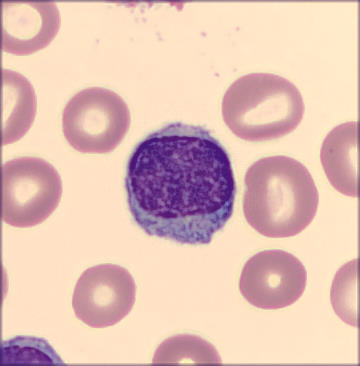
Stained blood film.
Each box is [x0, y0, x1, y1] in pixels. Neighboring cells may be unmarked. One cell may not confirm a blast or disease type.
[0, 333, 73, 365]: chronic lymphocytic leukemia cell
[123, 120, 237, 246]: chronic lymphocytic leukemia cell